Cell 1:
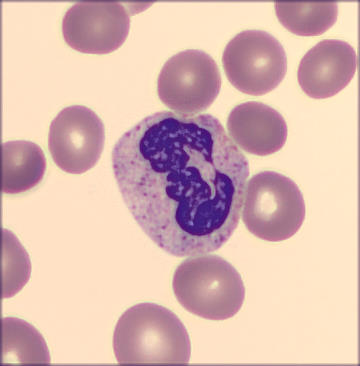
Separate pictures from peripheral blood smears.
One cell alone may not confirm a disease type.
Neutrophil.
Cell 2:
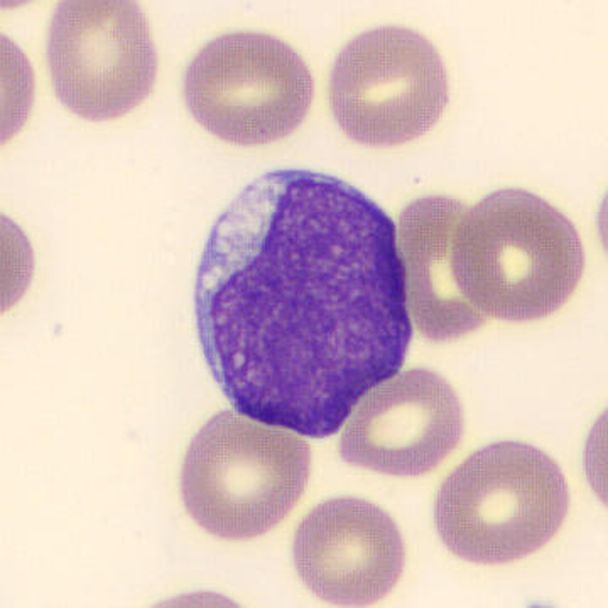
Myeloblast.
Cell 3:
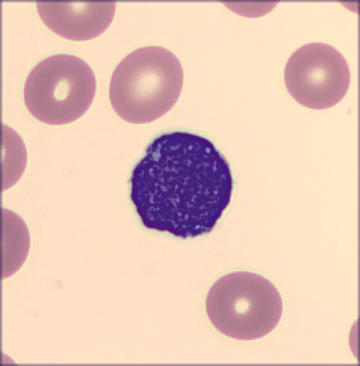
Lymphoblast.
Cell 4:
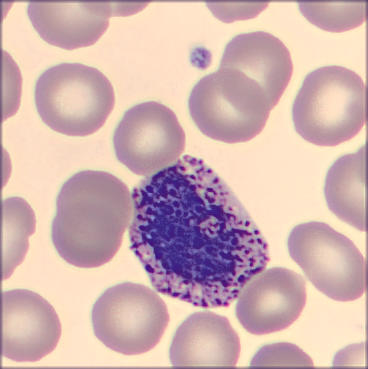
Basophil.
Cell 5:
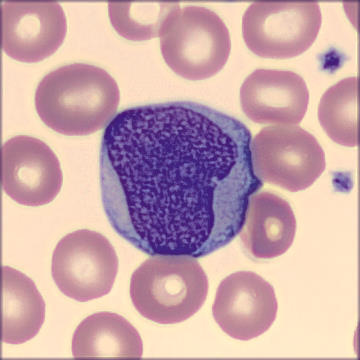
Myeloblast.
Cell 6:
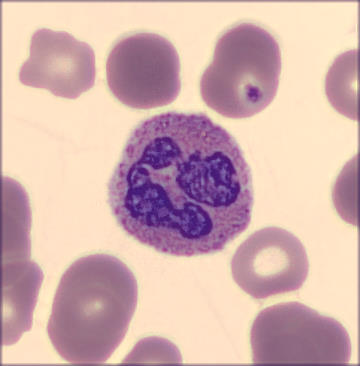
Eosinophil.